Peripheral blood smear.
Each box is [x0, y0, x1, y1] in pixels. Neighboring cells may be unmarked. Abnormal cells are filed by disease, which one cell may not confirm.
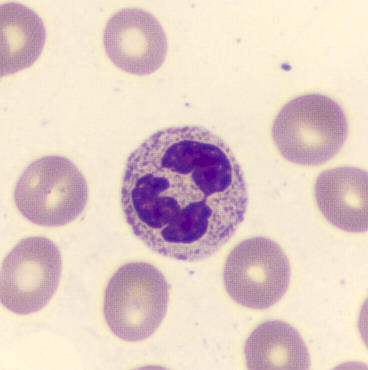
[117, 122, 250, 263]: neutrophil